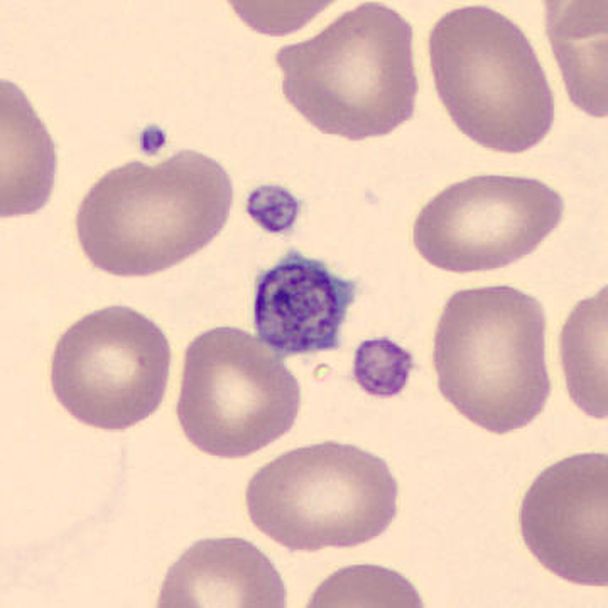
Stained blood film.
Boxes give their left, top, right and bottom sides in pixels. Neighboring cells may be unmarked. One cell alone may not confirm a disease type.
Giant platelet: left=250, top=254, right=354, bottom=357